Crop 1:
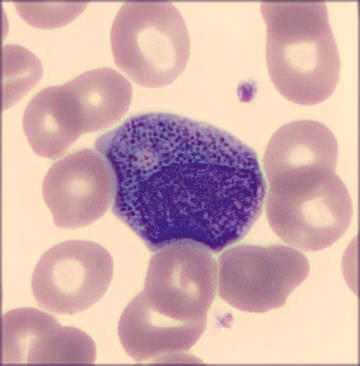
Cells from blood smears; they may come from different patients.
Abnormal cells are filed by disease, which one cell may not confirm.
Myelocyte.
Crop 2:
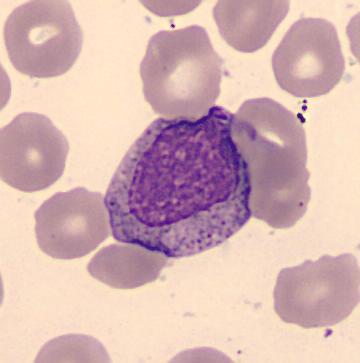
Myelocyte.